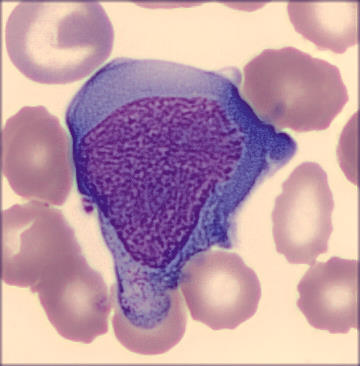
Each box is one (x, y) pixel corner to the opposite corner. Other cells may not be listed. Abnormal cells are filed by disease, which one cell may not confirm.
Stained blood film.
(69, 61) to (289, 283): hyperbasophilic/activated lymphocyte